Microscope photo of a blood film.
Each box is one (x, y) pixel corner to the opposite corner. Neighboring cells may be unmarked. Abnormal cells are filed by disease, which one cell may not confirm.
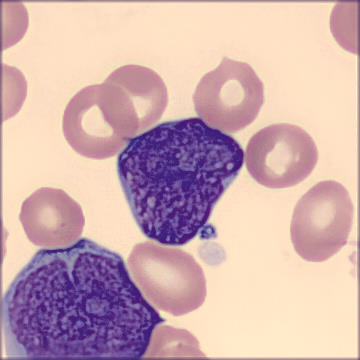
(5, 234) to (163, 359): undifferentiated blast
(115, 117) to (245, 246): undifferentiated blast